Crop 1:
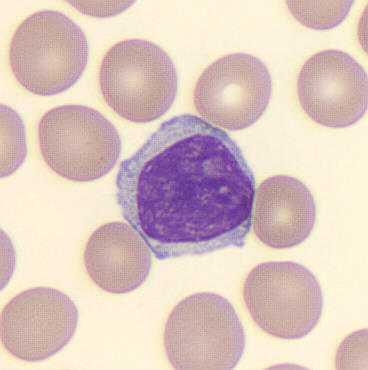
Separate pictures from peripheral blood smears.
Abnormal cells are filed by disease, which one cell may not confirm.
Mantle cell lymphoma cell.
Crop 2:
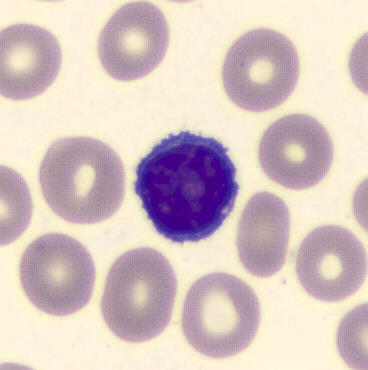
Lymphocyte.
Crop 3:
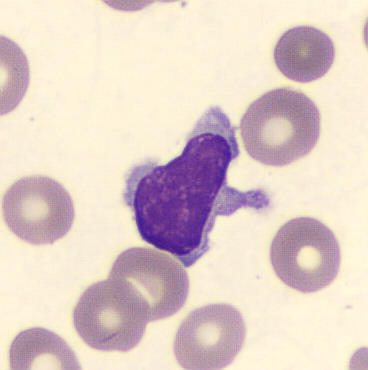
Lymphocyte.